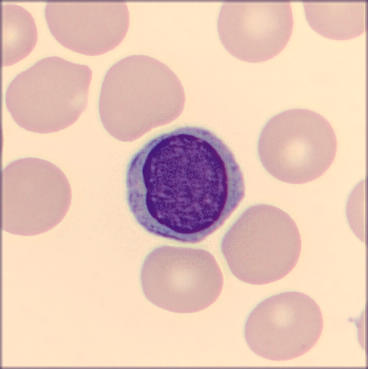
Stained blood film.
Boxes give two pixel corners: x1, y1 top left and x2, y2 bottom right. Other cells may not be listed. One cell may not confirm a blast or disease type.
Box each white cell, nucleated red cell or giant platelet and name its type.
Lymphocyte: x1=124 y1=124 x2=245 y2=243